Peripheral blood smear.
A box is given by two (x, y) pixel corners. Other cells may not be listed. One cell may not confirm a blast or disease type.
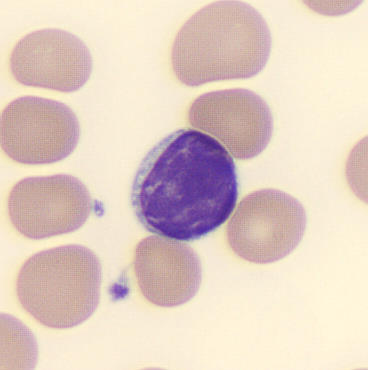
Chronic lymphocytic leukemia cell: (129, 125)-(241, 242)